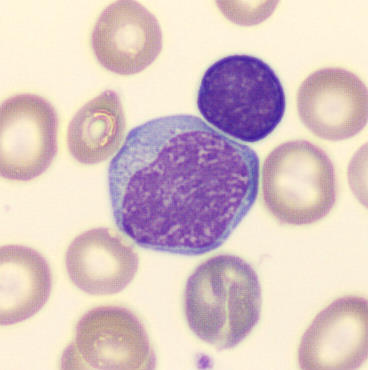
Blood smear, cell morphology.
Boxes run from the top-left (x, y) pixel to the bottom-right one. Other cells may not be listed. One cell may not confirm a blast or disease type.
Hyperbasophilic/activated lymphocyte: (104, 108) to (260, 261)
Lymphocyte: (195, 36) to (304, 140)